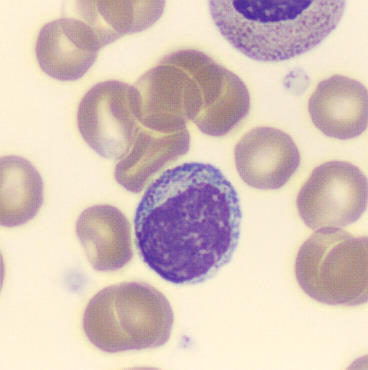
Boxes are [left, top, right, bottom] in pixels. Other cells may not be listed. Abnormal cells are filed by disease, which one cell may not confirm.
Blood smear, cell morphology.
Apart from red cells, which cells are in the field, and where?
Large granular lymphocyte: [129, 158, 247, 289]